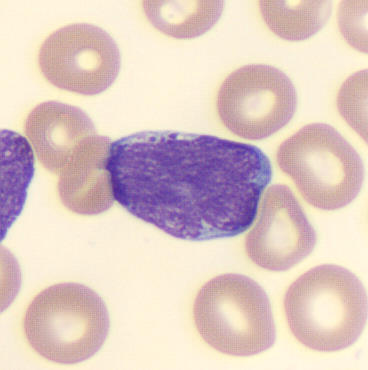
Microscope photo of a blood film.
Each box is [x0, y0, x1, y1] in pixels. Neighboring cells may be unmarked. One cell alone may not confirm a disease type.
Lymphoblast: [100, 121, 275, 245]